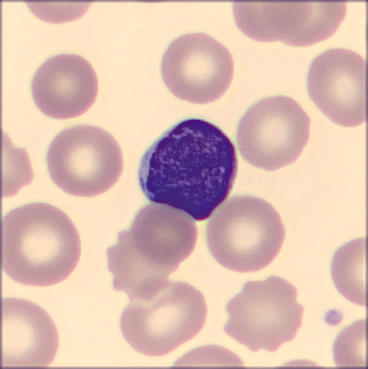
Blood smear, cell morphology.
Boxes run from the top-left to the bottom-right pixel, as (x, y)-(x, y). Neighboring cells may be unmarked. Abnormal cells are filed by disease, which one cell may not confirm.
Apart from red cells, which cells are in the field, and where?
Chronic lymphocytic leukemia cell: (136, 115)-(238, 221)